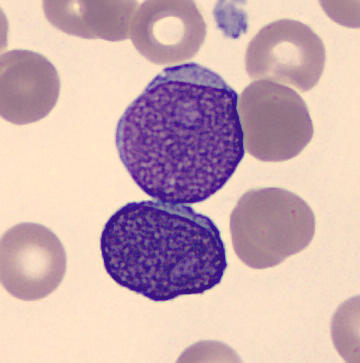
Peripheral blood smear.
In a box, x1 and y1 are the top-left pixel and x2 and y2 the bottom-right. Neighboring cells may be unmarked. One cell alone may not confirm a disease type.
Undifferentiated blast: x1=98 y1=198 x2=226 y2=303
Myeloblast: x1=114 y1=62 x2=245 y2=206